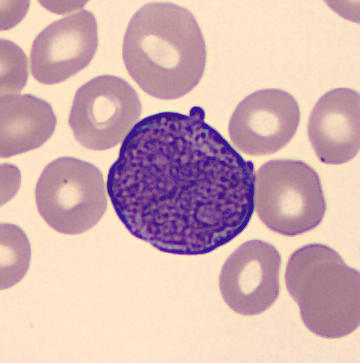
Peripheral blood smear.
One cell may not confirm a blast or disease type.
Cell type: acute promyelocytic leukemia (AML-M3) cell.